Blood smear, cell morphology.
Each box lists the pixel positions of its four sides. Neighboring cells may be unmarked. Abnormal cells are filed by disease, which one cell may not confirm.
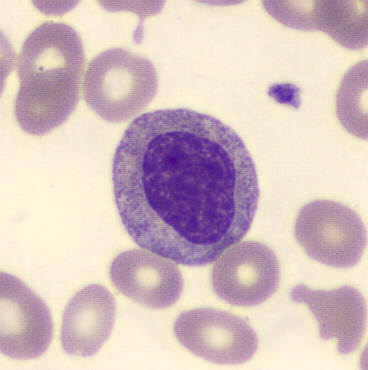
Myelocyte: left=109, top=107, right=261, bottom=268